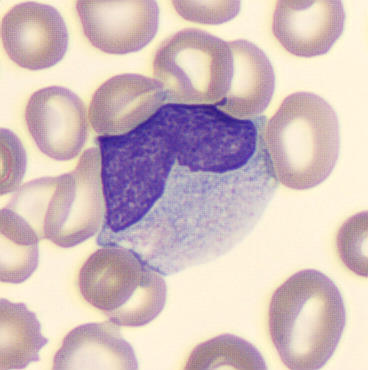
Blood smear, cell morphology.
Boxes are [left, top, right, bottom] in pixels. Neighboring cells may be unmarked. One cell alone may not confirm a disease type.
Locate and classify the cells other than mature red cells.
Metamyelocyte: [92, 87, 282, 278]